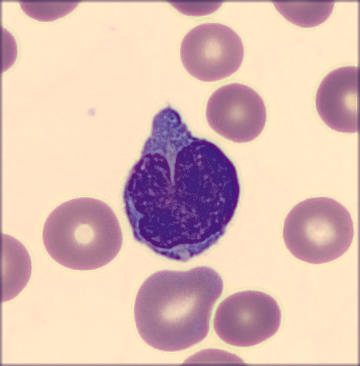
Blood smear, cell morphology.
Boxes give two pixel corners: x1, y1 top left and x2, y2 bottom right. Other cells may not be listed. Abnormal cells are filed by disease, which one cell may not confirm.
Follicular lymphoma cell: x1=120 y1=108 x2=242 y2=262